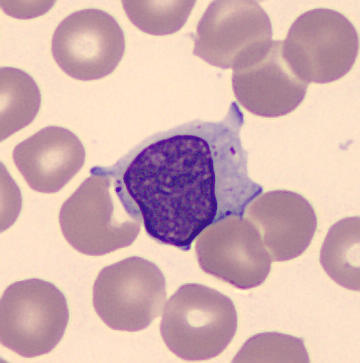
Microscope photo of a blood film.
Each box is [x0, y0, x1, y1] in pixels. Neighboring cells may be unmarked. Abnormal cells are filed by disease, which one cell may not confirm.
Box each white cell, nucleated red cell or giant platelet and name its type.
Large granular lymphocyte: [115, 116, 258, 251]